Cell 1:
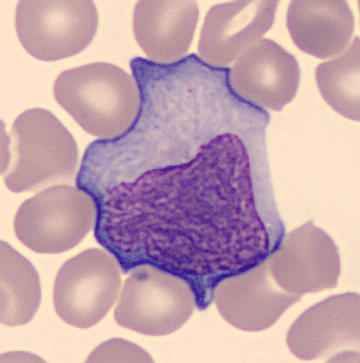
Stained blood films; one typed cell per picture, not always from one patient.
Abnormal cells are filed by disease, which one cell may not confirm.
Hyperbasophilic/activated lymphocyte.
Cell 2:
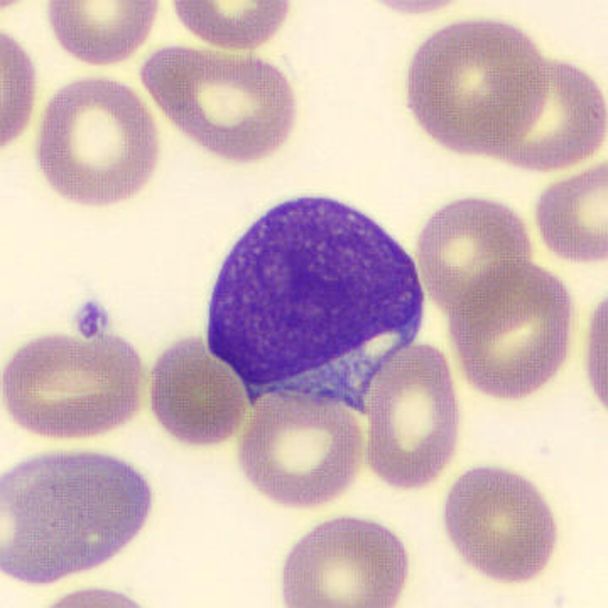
Undifferentiated blast.